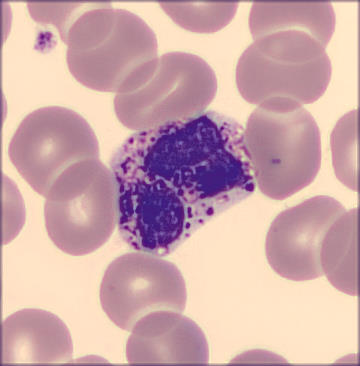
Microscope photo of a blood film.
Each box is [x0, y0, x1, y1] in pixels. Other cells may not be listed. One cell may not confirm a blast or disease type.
[109, 110, 256, 258]: basophil